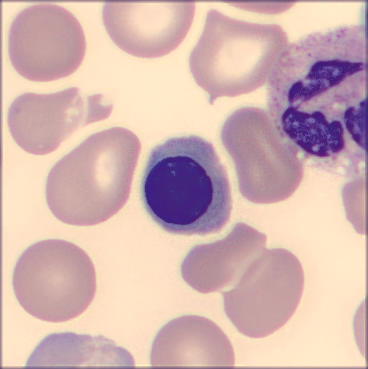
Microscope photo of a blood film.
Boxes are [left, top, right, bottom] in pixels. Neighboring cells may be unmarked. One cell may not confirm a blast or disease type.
[140, 134, 232, 237]: erythroblast
[250, 15, 368, 153]: neutrophil